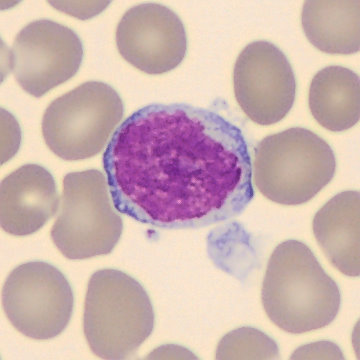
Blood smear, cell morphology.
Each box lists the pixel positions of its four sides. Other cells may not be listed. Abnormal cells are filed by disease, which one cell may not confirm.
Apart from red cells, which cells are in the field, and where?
Chronic lymphocytic leukemia cell: left=100, top=98, right=256, bottom=234